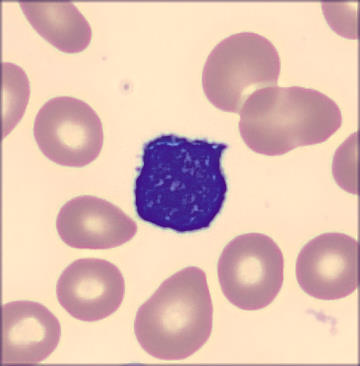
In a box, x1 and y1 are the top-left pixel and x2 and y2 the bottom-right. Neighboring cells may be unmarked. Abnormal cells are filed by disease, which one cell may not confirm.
Blood smear, cell morphology.
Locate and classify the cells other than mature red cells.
Lymphocyte: x1=131 y1=130 x2=228 y2=234